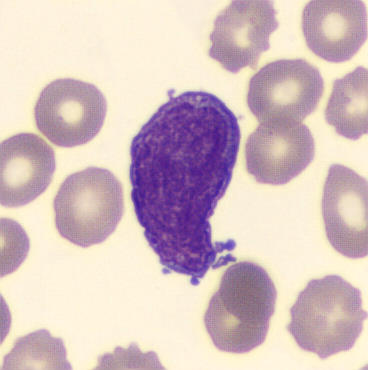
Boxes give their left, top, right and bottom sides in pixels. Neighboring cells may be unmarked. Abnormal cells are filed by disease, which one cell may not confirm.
Stained blood film.
Acute promyelocytic leukemia (AML-M3) cell: left=126, top=86, right=242, bottom=288